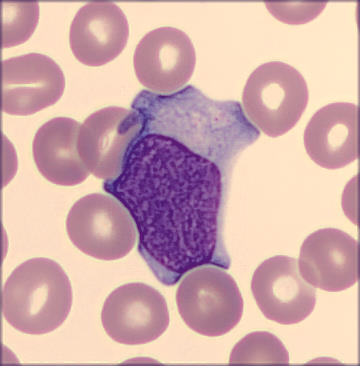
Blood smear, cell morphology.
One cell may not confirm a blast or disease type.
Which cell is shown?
This is a hyperbasophilic/activated lymphocyte.